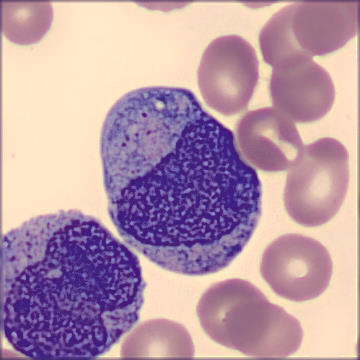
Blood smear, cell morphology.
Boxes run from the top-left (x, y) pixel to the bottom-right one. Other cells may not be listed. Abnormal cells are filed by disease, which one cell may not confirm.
Acute promyelocytic leukemia (AML-M3) cell: (2, 204) to (137, 360)
Acute promyelocytic leukemia (AML-M3) cell: (99, 85) to (262, 278)